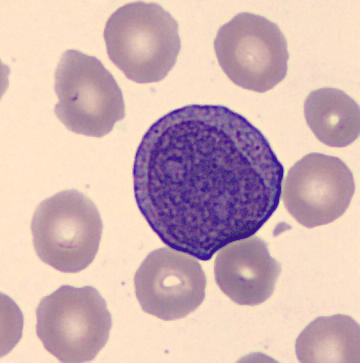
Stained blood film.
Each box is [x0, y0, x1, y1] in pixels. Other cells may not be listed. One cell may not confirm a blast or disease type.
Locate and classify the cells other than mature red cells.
Acute promyelocytic leukemia (AML-M3) cell: [130, 101, 283, 261]